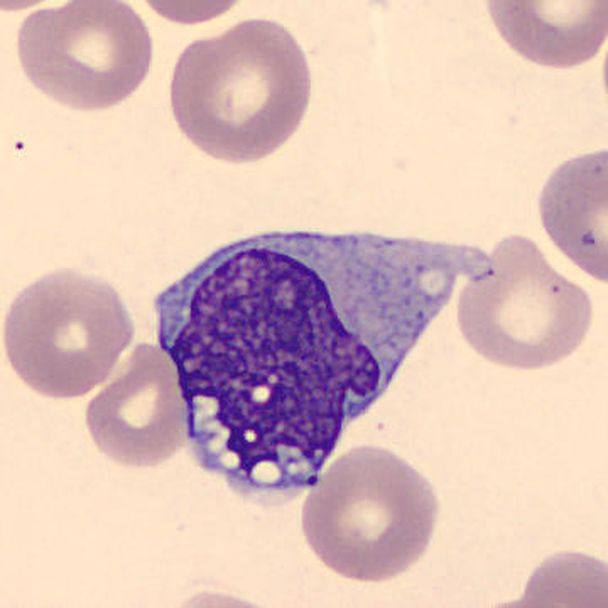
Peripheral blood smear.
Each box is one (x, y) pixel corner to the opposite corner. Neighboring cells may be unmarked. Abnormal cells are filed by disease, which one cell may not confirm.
Monocyte: (157, 233) to (452, 506)